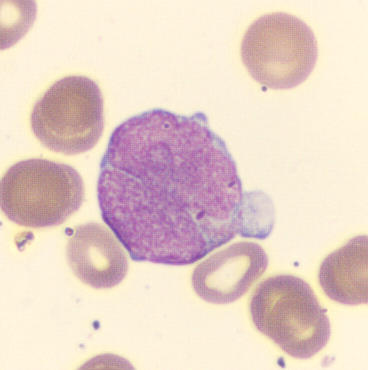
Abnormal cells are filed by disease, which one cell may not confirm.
Blood smear, cell morphology.
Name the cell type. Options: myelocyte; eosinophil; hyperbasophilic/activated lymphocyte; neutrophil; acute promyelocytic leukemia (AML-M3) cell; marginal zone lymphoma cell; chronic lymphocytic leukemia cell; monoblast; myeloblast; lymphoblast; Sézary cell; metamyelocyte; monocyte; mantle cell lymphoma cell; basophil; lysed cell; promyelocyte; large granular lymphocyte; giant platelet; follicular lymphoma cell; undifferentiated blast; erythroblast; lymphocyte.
Acute promyelocytic leukemia (AML-M3) cell.